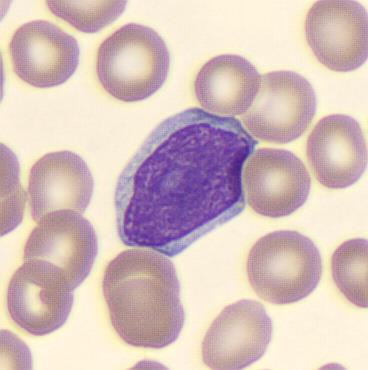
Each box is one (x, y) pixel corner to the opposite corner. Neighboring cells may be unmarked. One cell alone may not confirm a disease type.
Peripheral blood smear.
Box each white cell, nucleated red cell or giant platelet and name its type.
Lymphoblast: (111, 104) to (259, 259)